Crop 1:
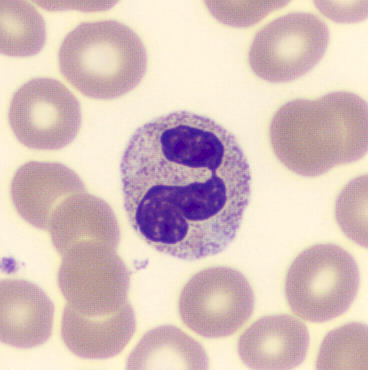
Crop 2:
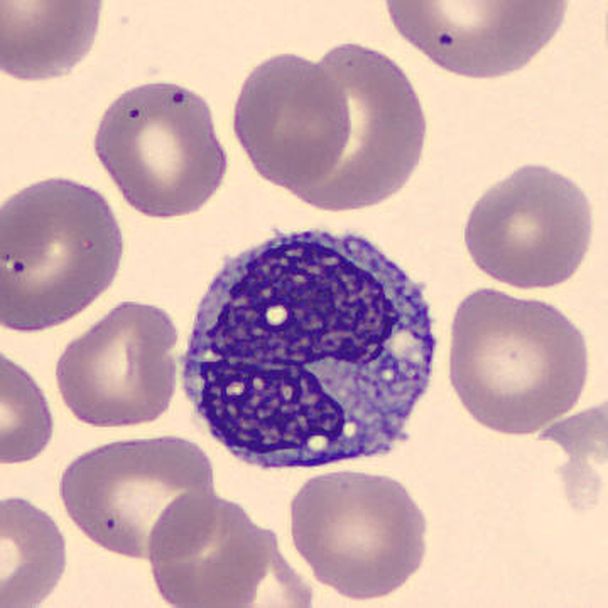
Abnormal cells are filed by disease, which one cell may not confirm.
Separate pictures from peripheral blood smears.
Crop 1: neutrophil
Crop 2: monocyte